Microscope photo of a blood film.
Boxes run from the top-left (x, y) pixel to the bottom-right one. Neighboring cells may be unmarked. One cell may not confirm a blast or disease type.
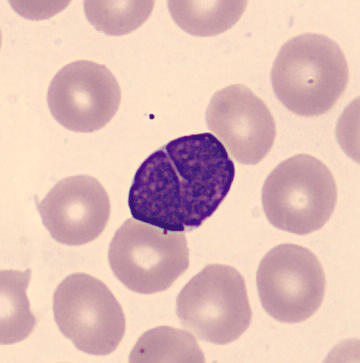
(126, 132) to (235, 235): follicular lymphoma cell